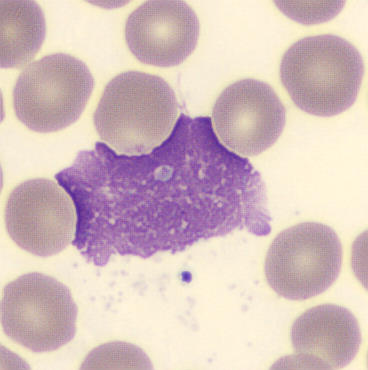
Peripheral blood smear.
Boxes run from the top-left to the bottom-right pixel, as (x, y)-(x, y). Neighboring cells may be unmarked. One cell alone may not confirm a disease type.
Lysed cell: (56, 116)-(272, 263)